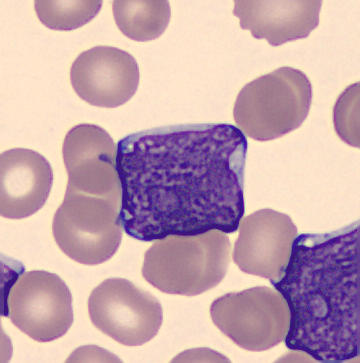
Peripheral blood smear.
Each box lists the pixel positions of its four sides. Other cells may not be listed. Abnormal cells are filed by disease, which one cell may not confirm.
Lymphoblast: left=114, top=120, right=246, bottom=243
Lymphoblast: left=267, top=207, right=345, bottom=363